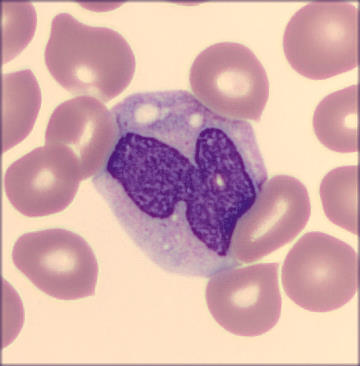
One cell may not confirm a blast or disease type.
Blood smear, cell morphology.
Monocyte.